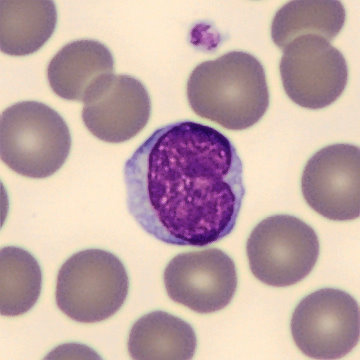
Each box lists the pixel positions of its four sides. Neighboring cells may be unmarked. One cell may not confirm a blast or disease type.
Blood smear, cell morphology.
left=122, top=117, right=249, bottom=250: follicular lymphoma cell